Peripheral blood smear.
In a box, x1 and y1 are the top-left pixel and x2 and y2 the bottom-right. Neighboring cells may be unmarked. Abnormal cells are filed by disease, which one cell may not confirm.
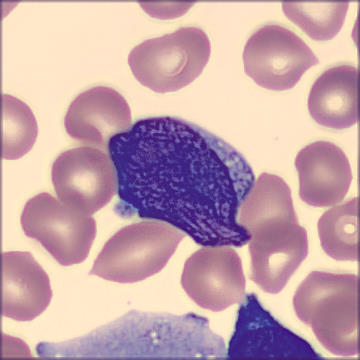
Lymphoblast: x1=106 y1=113 x2=255 y2=248